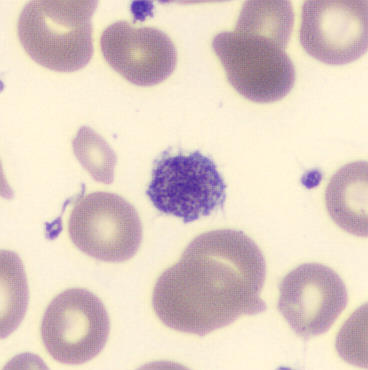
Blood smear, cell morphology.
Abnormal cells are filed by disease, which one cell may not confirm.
The cell is a giant platelet.